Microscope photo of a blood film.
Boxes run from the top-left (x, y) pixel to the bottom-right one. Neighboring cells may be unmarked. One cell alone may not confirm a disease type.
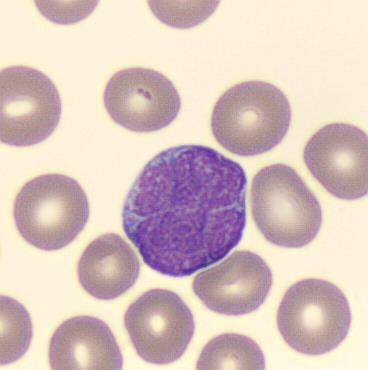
(119, 141) to (251, 278): undifferentiated blast